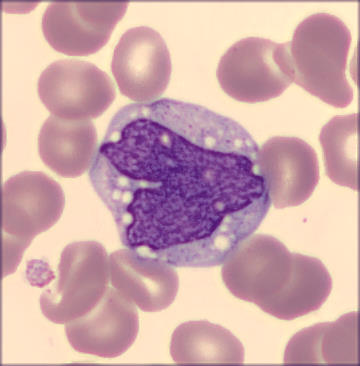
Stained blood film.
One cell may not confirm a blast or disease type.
Cell type: monocyte.